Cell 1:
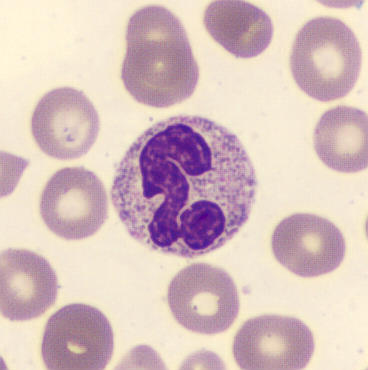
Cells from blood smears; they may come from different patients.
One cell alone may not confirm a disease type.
Neutrophil.
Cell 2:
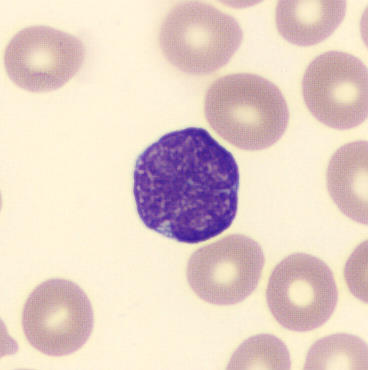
Mantle cell lymphoma cell.
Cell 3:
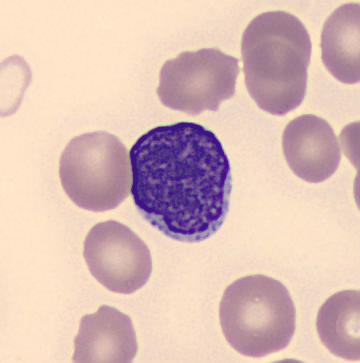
Lymphoblast.